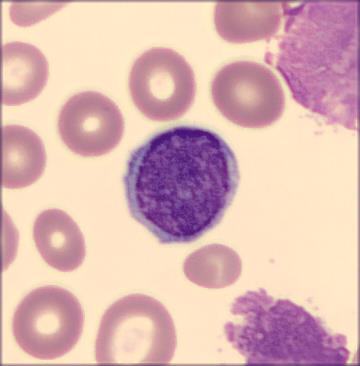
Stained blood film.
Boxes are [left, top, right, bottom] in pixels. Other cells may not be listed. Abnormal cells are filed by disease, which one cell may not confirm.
3 cells are marked: lysed cell (2) and chronic lymphocytic leukemia cell (1).
Chronic lymphocytic leukemia cell: [121, 123, 240, 245]
Lysed cell: [216, 279, 360, 362]
Lysed cell: [254, 2, 360, 120]